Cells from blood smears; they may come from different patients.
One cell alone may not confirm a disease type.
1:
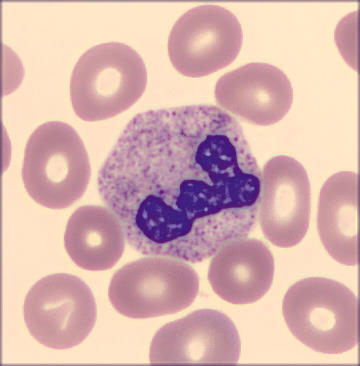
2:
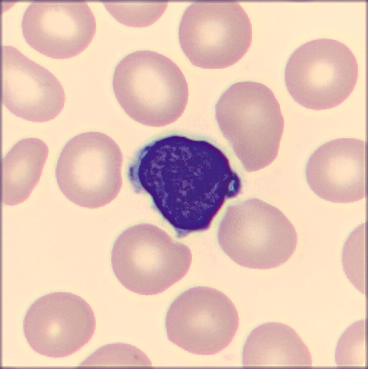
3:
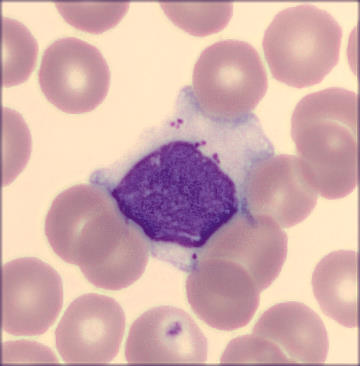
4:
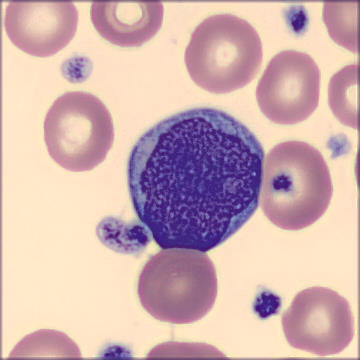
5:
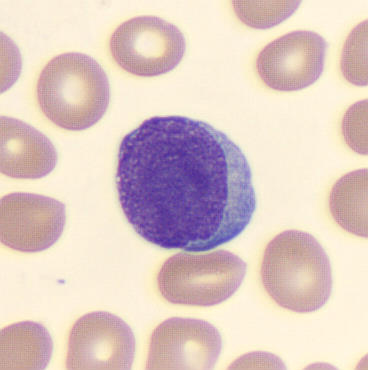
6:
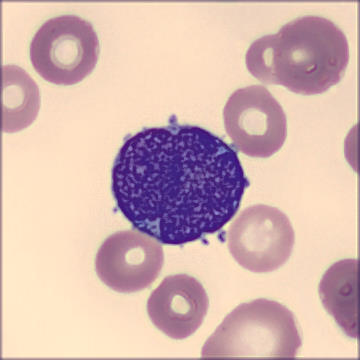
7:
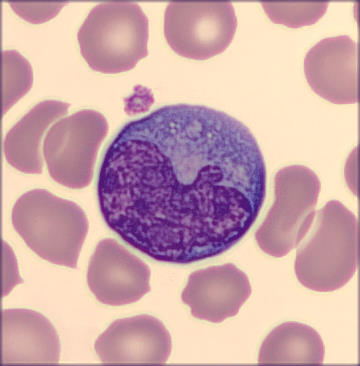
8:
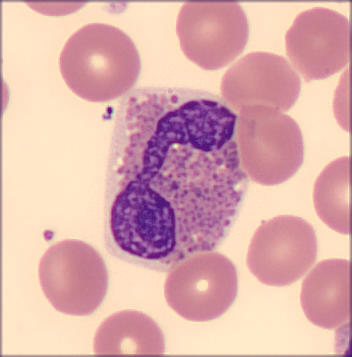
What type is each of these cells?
1: neutrophil
2: Sézary cell
3: large granular lymphocyte
4: myeloblast
5: myeloblast
6: undifferentiated blast
7: hyperbasophilic/activated lymphocyte
8: eosinophil